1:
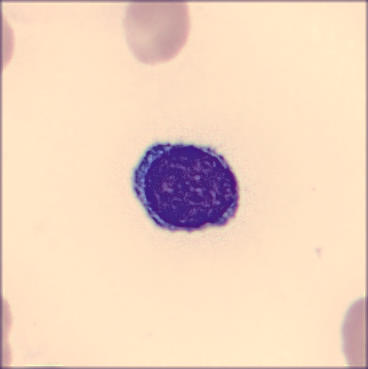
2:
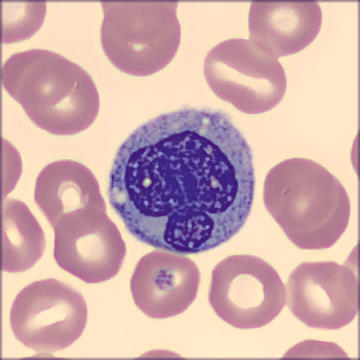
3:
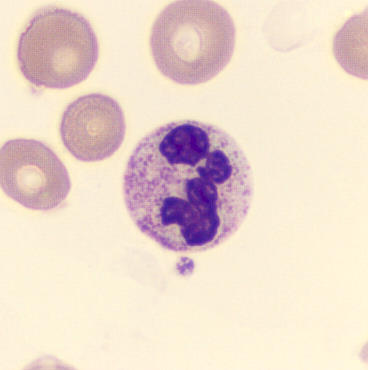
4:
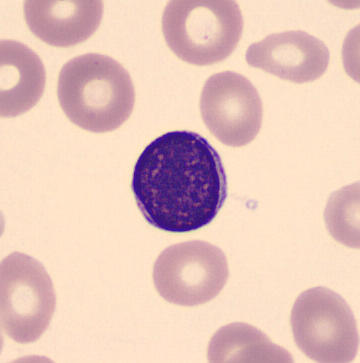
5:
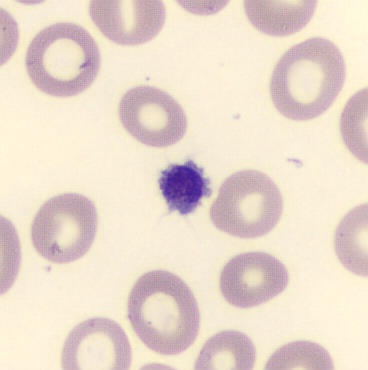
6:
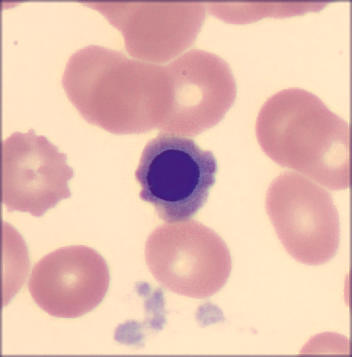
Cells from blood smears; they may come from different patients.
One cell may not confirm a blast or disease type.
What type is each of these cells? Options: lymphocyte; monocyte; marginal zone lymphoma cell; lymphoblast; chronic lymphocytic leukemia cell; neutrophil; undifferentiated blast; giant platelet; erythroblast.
1: chronic lymphocytic leukemia cell
2: monocyte
3: neutrophil
4: lymphocyte
5: giant platelet
6: erythroblast